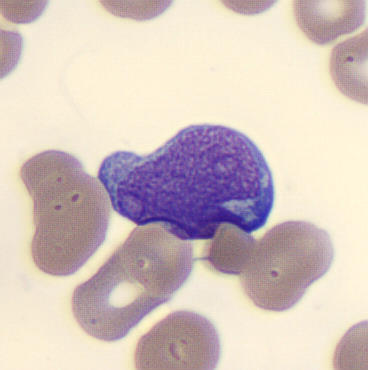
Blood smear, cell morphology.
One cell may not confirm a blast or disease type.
Cell type: myeloblast.